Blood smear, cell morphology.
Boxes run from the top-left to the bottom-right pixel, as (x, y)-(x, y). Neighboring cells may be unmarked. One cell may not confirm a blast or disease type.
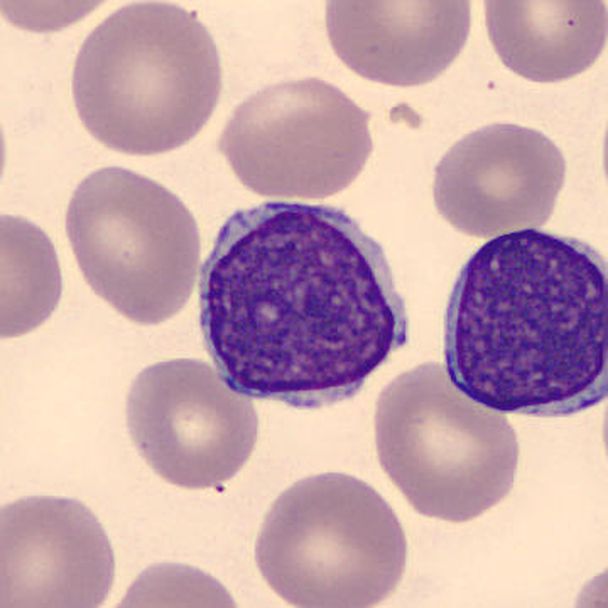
Marginal zone lymphoma cell: (196, 200)-(409, 409)
Marginal zone lymphoma cell: (443, 225)-(606, 419)